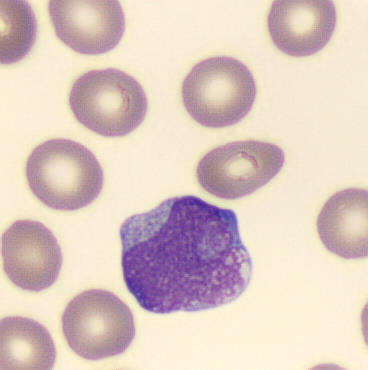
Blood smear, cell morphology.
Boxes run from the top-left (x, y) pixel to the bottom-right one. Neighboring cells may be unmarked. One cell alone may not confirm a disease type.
(115, 191) to (255, 316): undifferentiated blast